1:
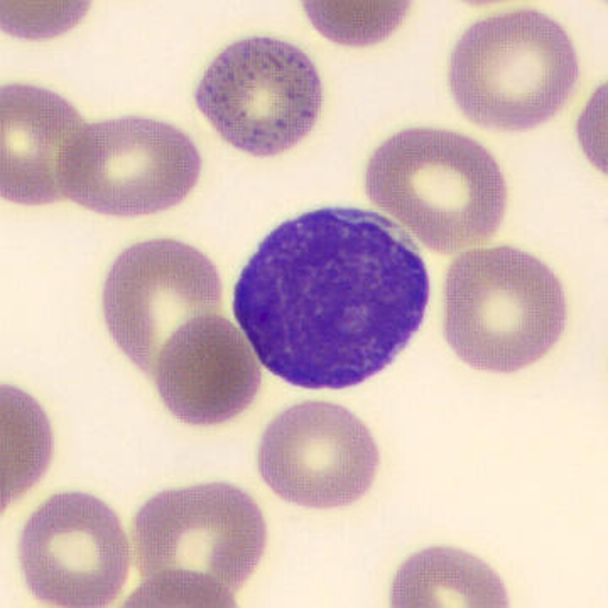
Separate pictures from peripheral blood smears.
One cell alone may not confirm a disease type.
Undifferentiated blast.
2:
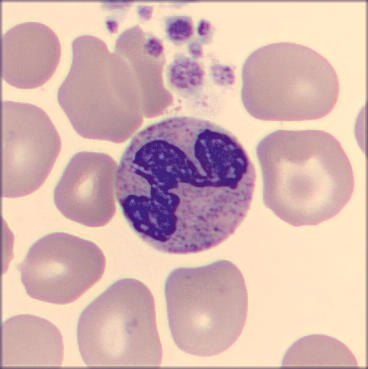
Neutrophil.
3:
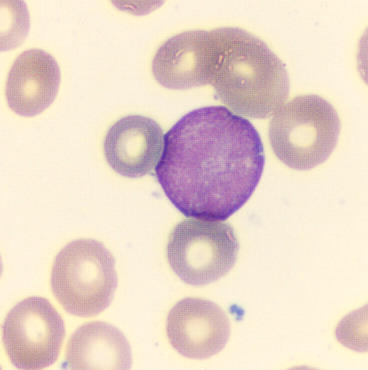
Lymphoblast.
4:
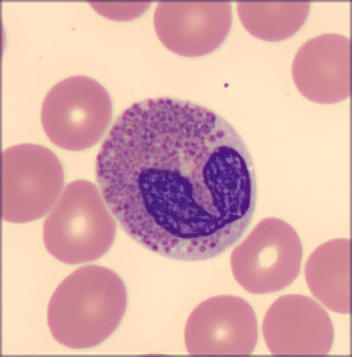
Eosinophil.
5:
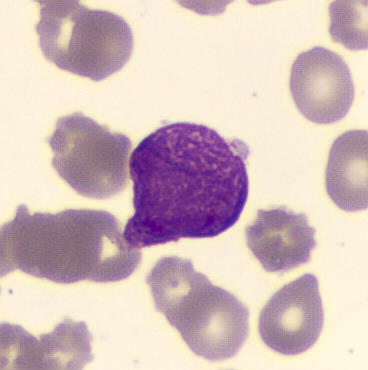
Acute promyelocytic leukemia (AML-M3) cell.
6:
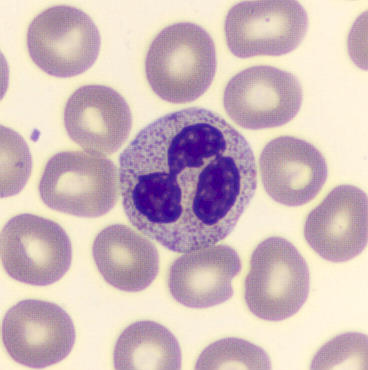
Neutrophil.